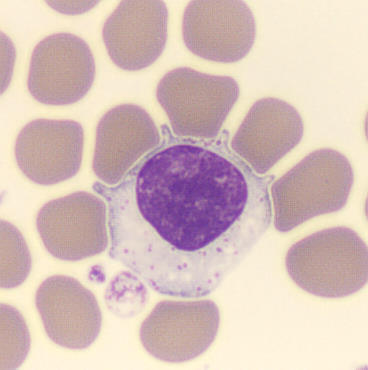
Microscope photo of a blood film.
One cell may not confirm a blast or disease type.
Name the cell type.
The cell is a large granular lymphocyte.